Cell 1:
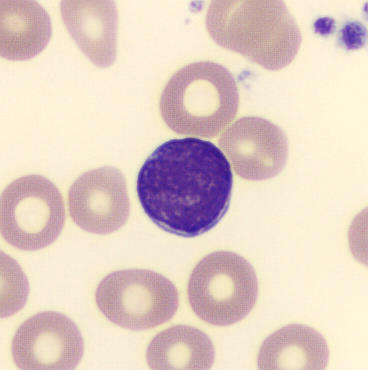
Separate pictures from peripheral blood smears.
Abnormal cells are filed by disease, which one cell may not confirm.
Lymphocyte.
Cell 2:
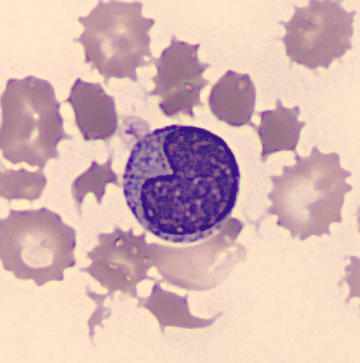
Metamyelocyte.